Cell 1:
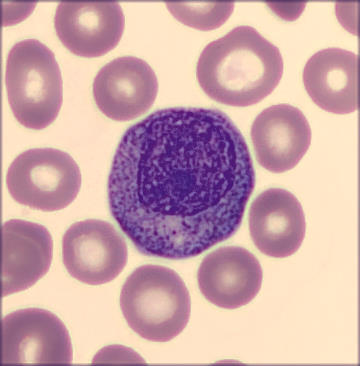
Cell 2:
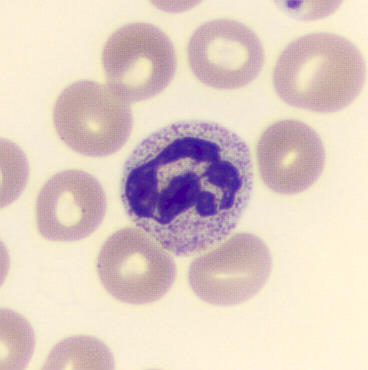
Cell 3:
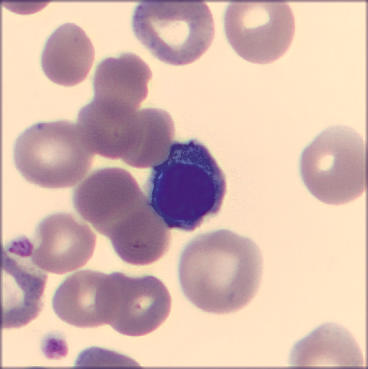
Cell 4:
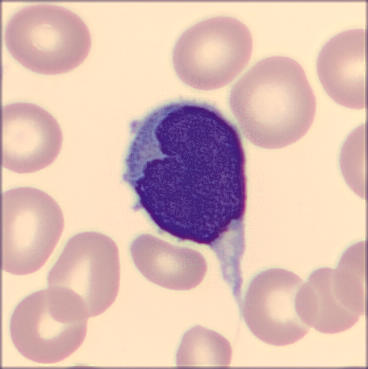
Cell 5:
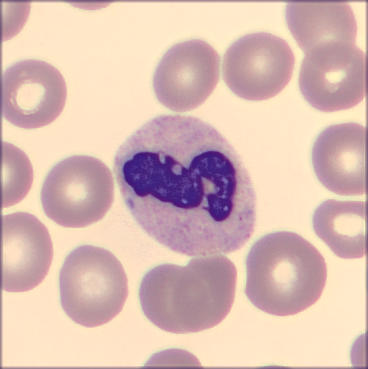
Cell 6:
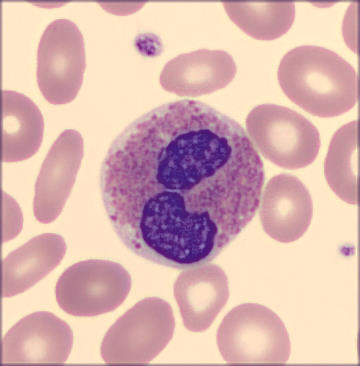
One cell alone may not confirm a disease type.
Separate pictures from peripheral blood smears.
Cell 1: promyelocyte
Cell 2: neutrophil
Cell 3: erythroblast
Cell 4: Sézary cell
Cell 5: neutrophil
Cell 6: eosinophil